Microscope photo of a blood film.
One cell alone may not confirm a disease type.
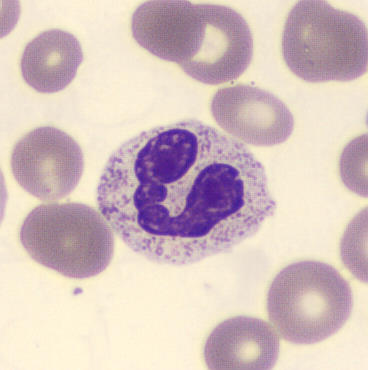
Classified as a neutrophil.